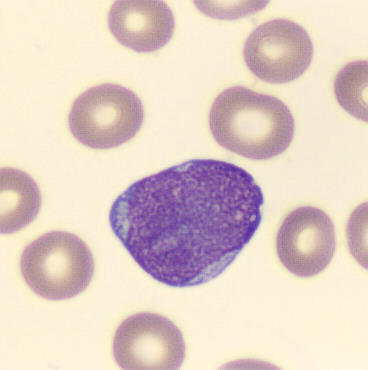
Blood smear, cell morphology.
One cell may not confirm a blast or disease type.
This is an undifferentiated blast.